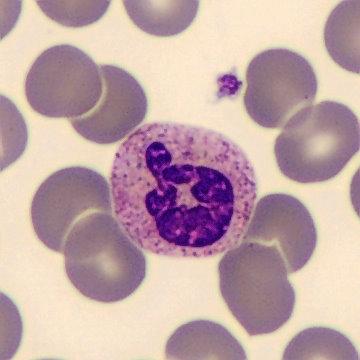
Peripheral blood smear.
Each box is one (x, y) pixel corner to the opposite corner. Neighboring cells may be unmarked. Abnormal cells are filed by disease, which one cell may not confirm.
(108, 117) to (258, 263): neutrophil